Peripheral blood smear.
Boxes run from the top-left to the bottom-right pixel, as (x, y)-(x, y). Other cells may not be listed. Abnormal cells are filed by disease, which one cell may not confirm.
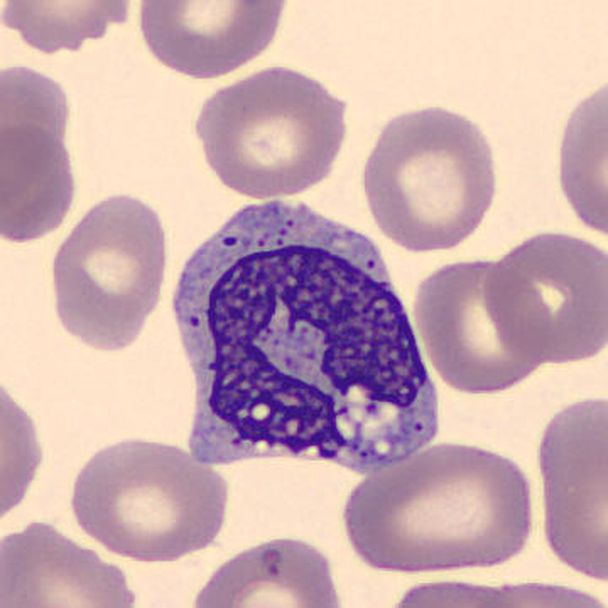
(168, 198)-(439, 479): monocyte